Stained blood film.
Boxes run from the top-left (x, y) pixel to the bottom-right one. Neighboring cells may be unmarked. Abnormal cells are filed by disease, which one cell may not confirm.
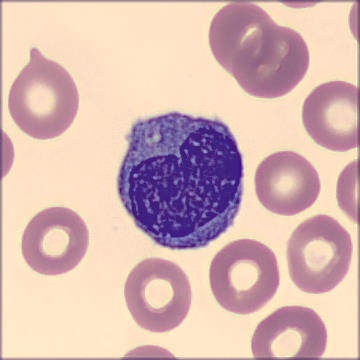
Monocyte: (115, 109) to (248, 253)